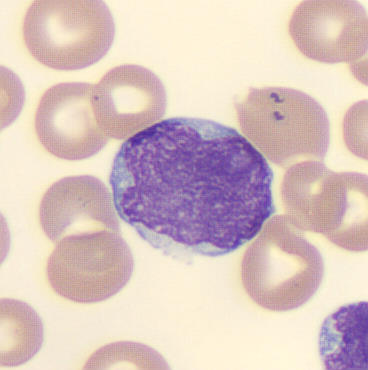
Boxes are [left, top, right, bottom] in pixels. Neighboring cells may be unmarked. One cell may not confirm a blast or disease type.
Stained blood film.
Lymphoblast: [108, 113, 274, 263]